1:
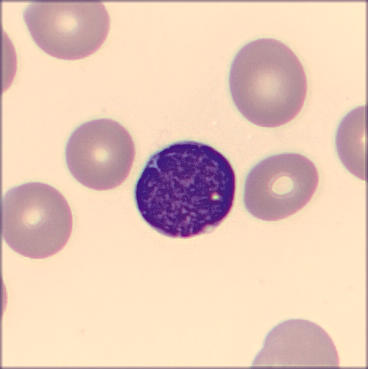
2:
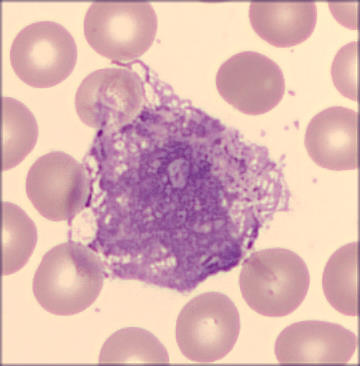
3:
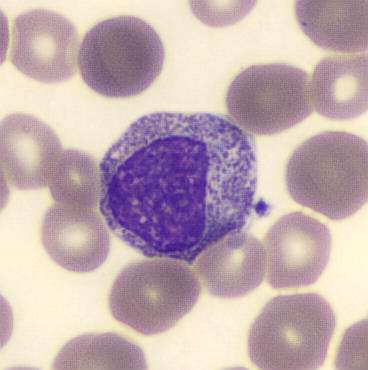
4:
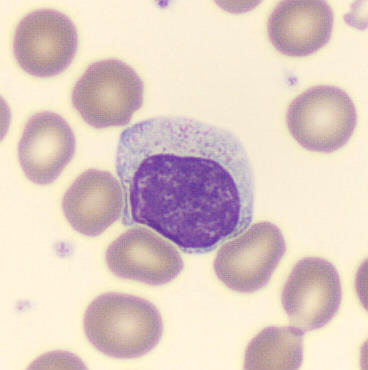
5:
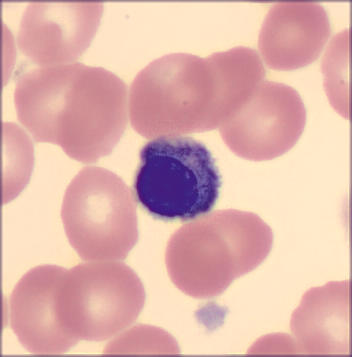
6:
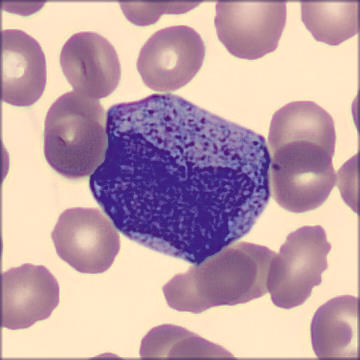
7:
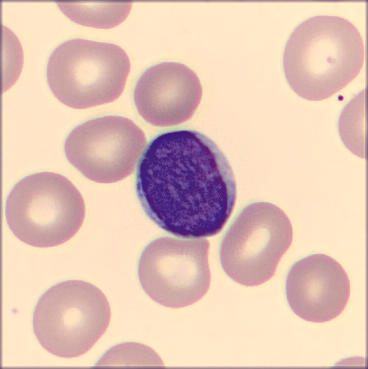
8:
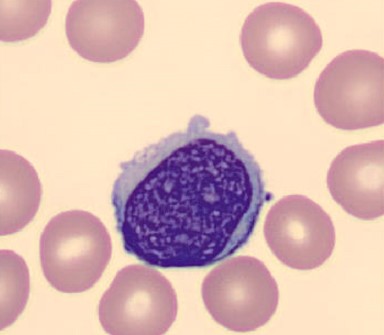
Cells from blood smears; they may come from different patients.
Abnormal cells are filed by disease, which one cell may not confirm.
1: lymphoblast
2: lysed cell
3: myelocyte
4: large granular lymphocyte
5: erythroblast
6: acute promyelocytic leukemia (AML-M3) cell
7: chronic lymphocytic leukemia cell
8: mantle cell lymphoma cell